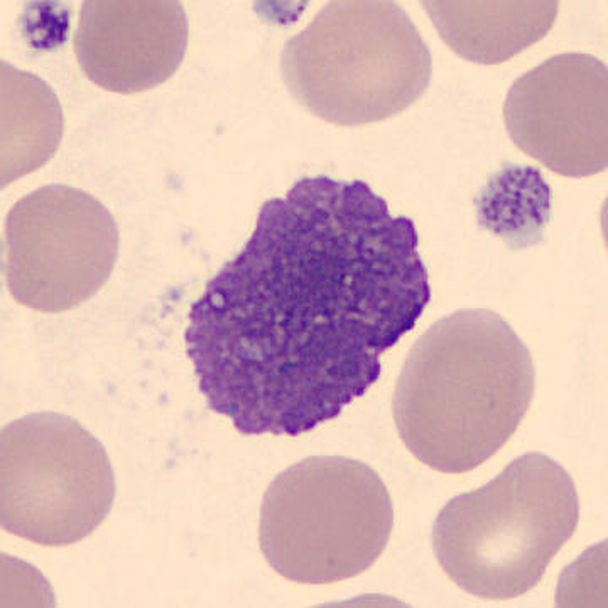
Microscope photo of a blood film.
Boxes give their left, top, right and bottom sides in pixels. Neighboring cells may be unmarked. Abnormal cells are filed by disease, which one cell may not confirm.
left=184, top=174, right=432, bottom=439: lysed cell